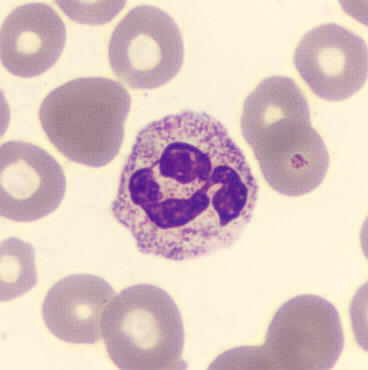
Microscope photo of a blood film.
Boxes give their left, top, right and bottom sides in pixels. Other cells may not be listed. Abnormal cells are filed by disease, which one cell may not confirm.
Neutrophil: left=113, top=106, right=258, bottom=261